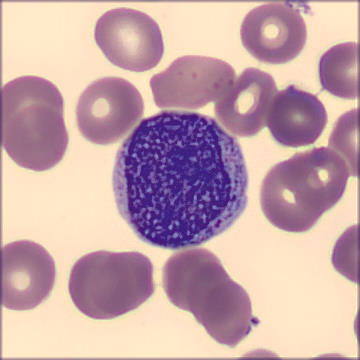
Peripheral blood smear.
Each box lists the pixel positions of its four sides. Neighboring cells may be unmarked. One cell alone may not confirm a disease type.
left=111, top=110, right=251, bottom=251: acute promyelocytic leukemia (AML-M3) cell